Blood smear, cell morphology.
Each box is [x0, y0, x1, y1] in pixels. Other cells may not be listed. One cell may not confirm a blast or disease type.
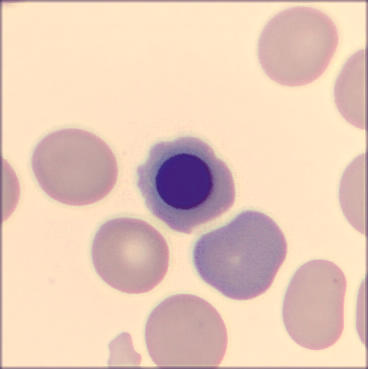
Erythroblast: [137, 134, 235, 230]